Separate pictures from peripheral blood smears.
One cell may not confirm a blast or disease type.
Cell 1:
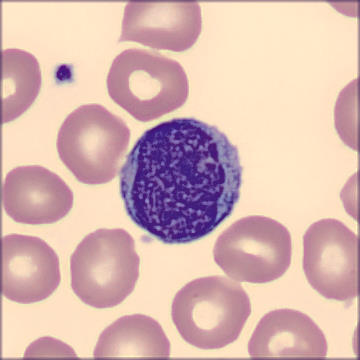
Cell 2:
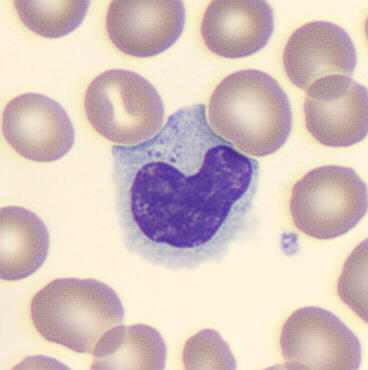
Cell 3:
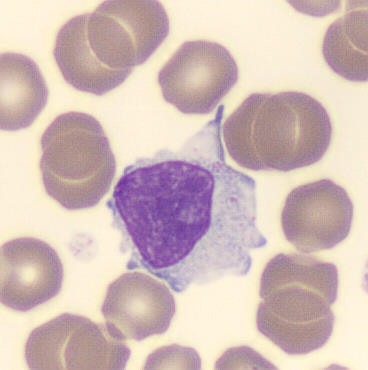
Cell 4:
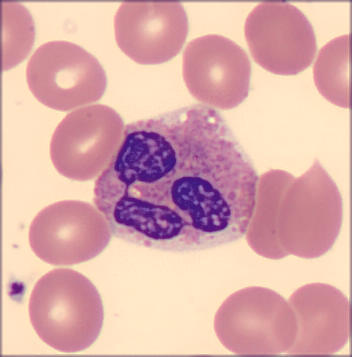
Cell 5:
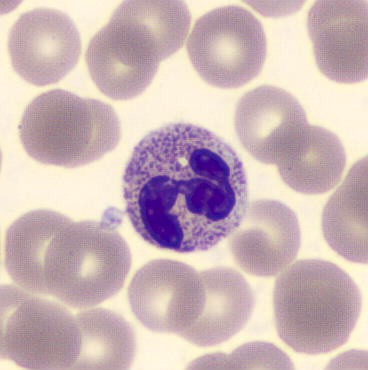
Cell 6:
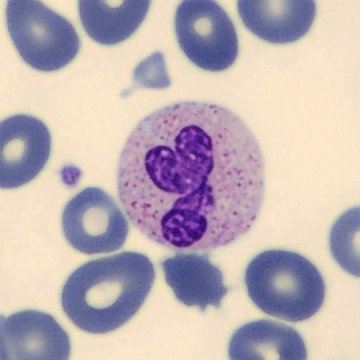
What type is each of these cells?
Cell 1: mantle cell lymphoma cell
Cell 2: large granular lymphocyte
Cell 3: large granular lymphocyte
Cell 4: eosinophil
Cell 5: neutrophil
Cell 6: neutrophil